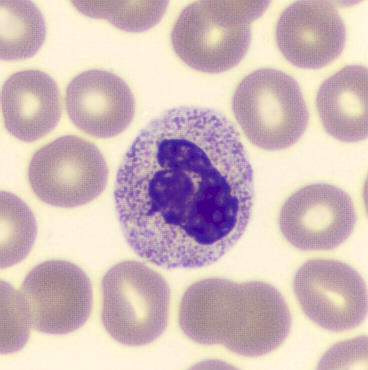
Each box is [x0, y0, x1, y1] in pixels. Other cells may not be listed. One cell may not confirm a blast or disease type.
Stained blood film.
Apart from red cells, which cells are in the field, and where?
Neutrophil: [110, 104, 258, 271]